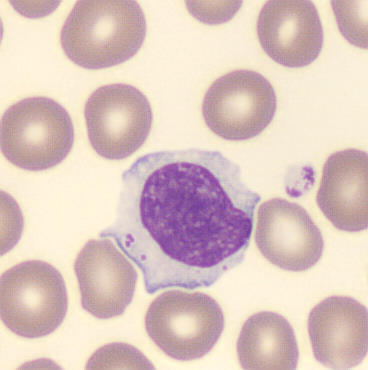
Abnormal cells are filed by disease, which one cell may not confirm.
Peripheral blood smear.
The cell is a large granular lymphocyte.